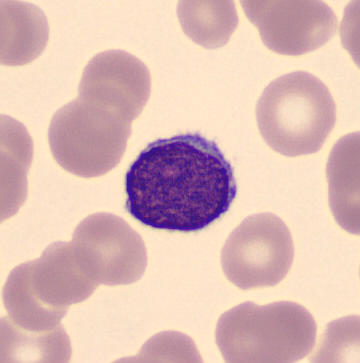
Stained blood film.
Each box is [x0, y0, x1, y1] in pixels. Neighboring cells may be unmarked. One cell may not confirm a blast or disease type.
Marginal zone lymphoma cell: [123, 131, 238, 234]